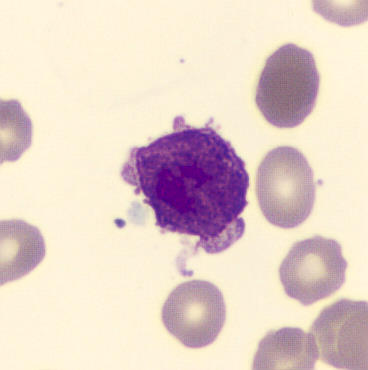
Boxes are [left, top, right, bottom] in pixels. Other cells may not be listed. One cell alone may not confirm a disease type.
Microscope photo of a blood film.
Acute promyelocytic leukemia (AML-M3) cell: [122, 115, 252, 253]